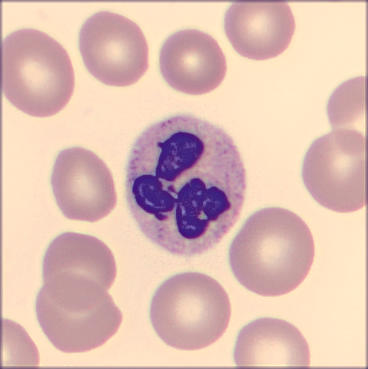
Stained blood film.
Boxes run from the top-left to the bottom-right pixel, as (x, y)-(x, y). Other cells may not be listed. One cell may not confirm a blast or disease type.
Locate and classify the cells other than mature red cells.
Neutrophil: (124, 113)-(247, 258)